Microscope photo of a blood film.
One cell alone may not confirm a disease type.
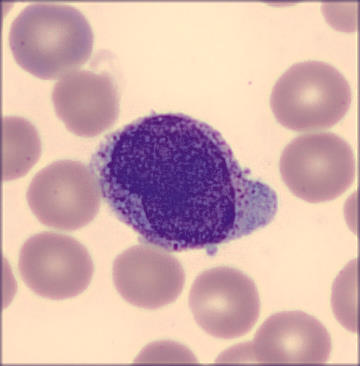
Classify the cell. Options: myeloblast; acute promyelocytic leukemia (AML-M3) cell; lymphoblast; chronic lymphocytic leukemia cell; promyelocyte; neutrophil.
Acute promyelocytic leukemia (AML-M3) cell.